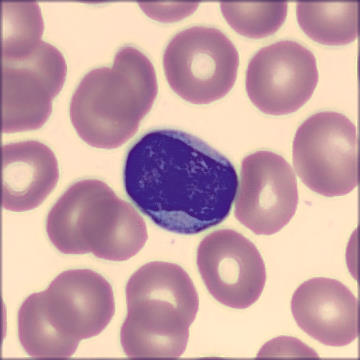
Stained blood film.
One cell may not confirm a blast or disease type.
Cell type: chronic lymphocytic leukemia cell.